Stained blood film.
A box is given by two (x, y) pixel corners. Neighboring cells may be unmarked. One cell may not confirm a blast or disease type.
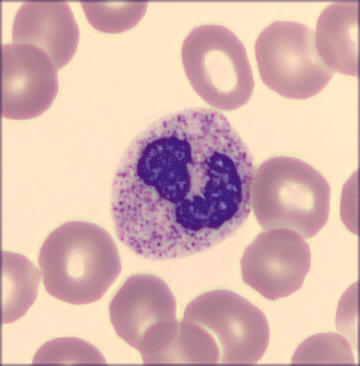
Neutrophil: (108, 107)-(255, 261)